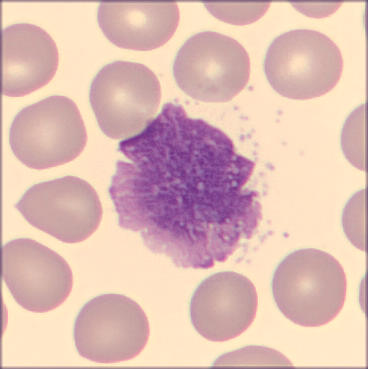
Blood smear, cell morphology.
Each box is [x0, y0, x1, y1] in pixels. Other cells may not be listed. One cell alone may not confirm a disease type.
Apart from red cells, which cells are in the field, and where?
Lysed cell: [107, 104, 261, 269]